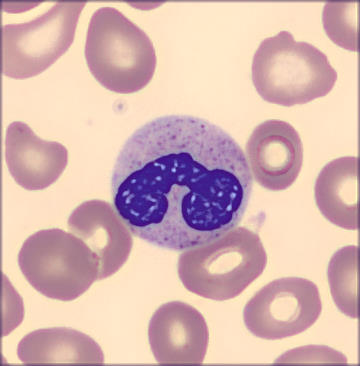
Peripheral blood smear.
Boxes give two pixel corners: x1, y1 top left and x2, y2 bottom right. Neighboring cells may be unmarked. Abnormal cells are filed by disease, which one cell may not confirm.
x1=110 y1=114 x2=254 y2=254: neutrophil